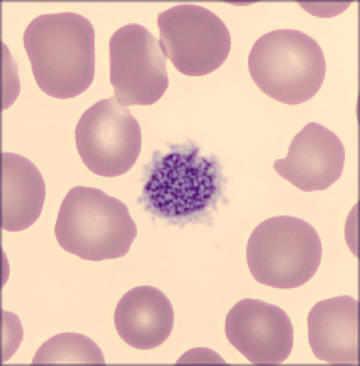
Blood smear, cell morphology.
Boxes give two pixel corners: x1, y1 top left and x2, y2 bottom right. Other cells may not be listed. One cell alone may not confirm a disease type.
x1=139 y1=143 x2=224 y2=227: giant platelet